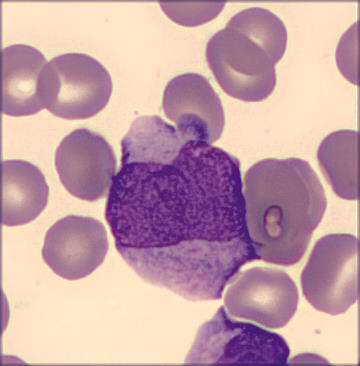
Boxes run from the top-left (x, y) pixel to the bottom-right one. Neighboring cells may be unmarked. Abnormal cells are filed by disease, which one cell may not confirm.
Stained blood film.
Acute promyelocytic leukemia (AML-M3) cell: (100, 117) to (253, 301)